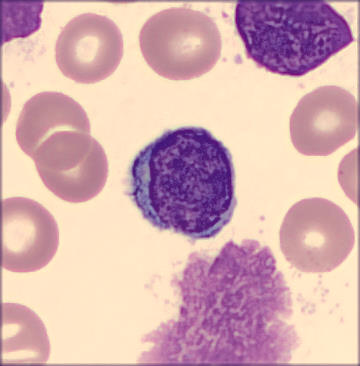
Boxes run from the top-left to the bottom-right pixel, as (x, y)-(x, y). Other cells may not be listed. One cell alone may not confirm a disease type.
Blood smear, cell morphology.
(126, 124)-(237, 239): chronic lymphocytic leukemia cell
(149, 237)-(298, 366): lysed cell
(227, 0)-(341, 76): chronic lymphocytic leukemia cell
3 cells are marked: chronic lymphocytic leukemia cell (2) and lysed cell (1).